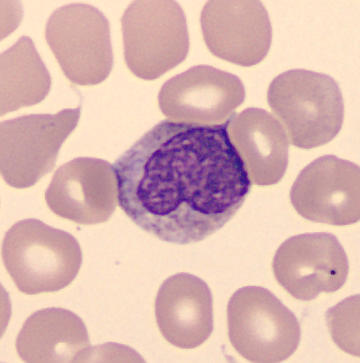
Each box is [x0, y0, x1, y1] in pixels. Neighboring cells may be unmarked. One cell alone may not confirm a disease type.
Peripheral blood smear.
Metamyelocyte: [113, 116, 253, 247]